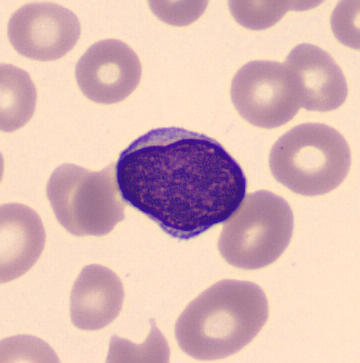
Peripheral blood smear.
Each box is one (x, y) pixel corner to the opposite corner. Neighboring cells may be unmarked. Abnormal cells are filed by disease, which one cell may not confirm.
(113, 124) to (248, 240): lymphoblast